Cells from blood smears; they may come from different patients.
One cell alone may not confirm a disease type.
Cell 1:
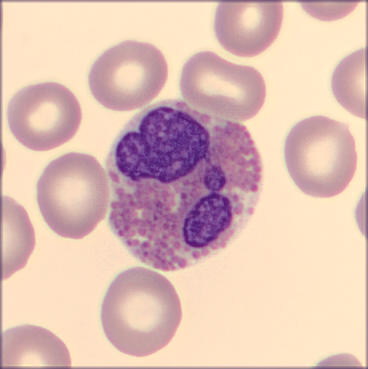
Eosinophil.
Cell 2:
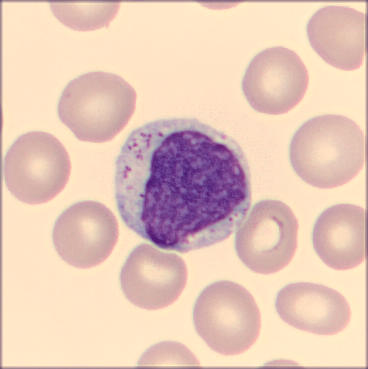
Large granular lymphocyte.